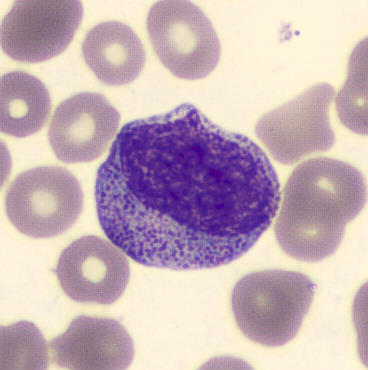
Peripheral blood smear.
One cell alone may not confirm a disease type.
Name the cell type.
Promyelocyte.